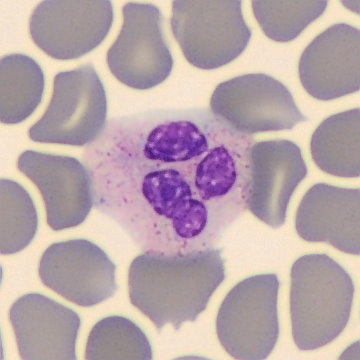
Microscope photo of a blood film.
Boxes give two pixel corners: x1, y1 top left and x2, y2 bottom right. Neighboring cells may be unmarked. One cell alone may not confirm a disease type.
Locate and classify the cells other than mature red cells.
Neutrophil: x1=85 y1=109 x2=258 y2=261